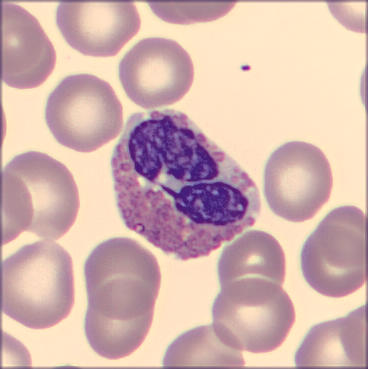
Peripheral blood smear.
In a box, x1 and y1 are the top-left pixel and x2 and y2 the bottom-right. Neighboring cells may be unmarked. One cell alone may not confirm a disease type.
Eosinophil: x1=109 y1=104 x2=258 y2=261